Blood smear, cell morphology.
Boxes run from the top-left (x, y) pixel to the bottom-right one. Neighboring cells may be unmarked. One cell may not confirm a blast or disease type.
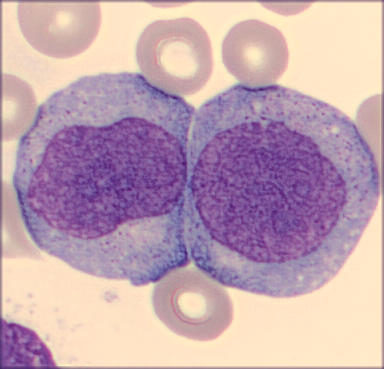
Lysed cell: (0, 313) to (62, 366)
Monoblast: (10, 68) to (202, 288)
Monoblast: (185, 83) to (376, 298)
3 cells are marked: monoblast (2) and lysed cell (1).